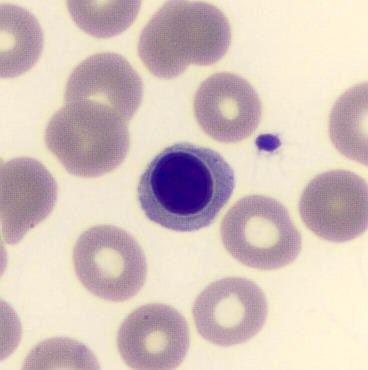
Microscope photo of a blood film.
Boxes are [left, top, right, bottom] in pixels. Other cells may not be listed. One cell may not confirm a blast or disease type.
Erythroblast: [136, 139, 237, 233]